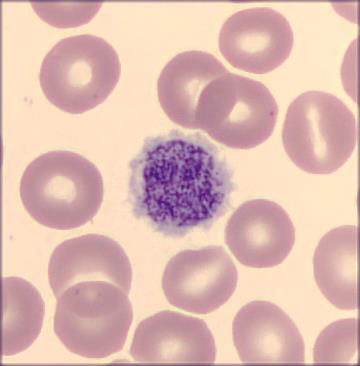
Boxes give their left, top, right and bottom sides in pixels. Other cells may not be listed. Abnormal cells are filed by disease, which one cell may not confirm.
Microscope photo of a blood film.
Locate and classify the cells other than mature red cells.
Giant platelet: left=126, top=130, right=232, bottom=238